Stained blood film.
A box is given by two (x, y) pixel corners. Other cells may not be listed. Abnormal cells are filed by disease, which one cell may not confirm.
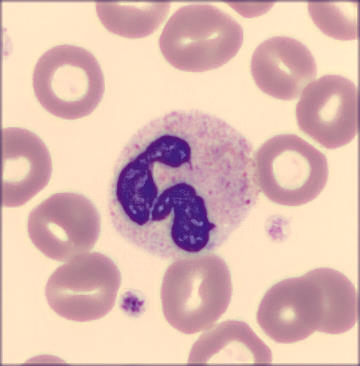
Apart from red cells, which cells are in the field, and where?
Neutrophil: (107, 108)-(258, 259)